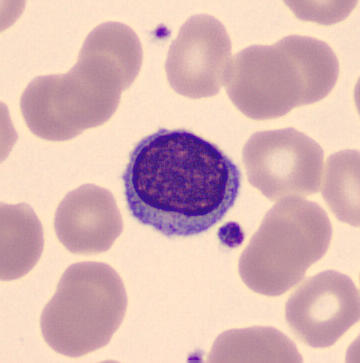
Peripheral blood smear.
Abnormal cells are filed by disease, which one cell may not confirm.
The cell is a marginal zone lymphoma cell.